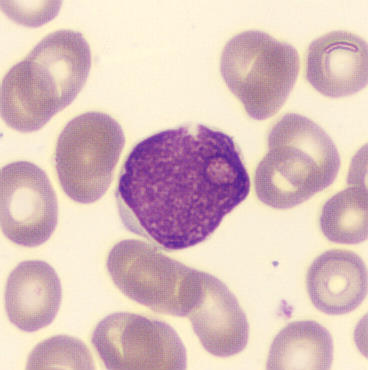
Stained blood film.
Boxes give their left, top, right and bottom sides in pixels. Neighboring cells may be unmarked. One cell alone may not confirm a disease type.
Lymphoblast: left=116, top=117, right=250, bottom=253